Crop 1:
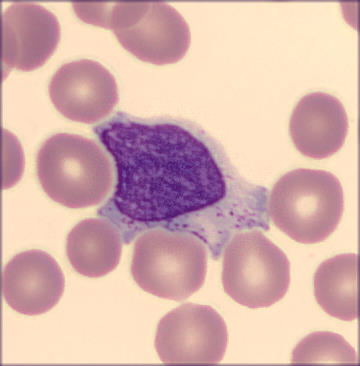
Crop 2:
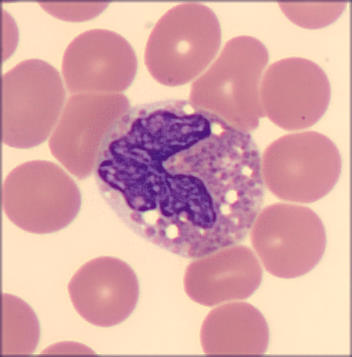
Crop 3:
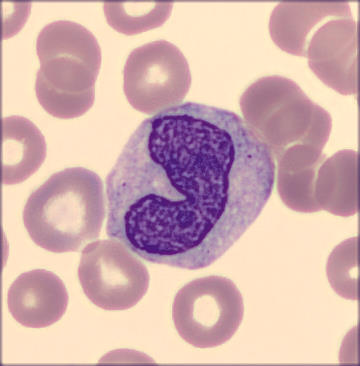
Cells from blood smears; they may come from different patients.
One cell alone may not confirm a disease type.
Crop 1: large granular lymphocyte
Crop 2: eosinophil
Crop 3: monocyte